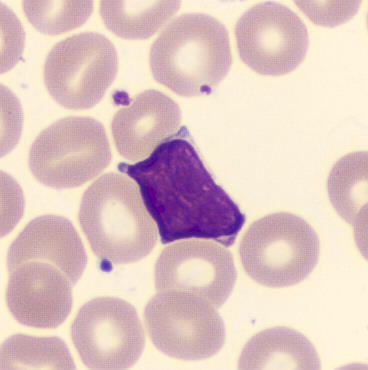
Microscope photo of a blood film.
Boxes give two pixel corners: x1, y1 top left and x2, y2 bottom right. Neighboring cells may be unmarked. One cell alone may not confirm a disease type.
x1=128 y1=125 x2=245 y2=247: follicular lymphoma cell